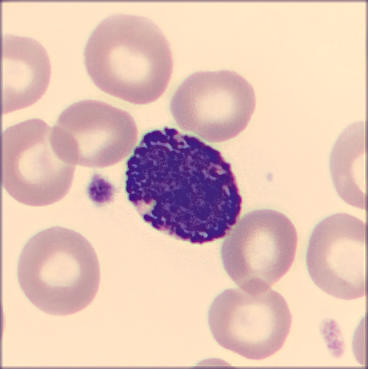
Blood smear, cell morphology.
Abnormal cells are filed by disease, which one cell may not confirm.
Basophil.